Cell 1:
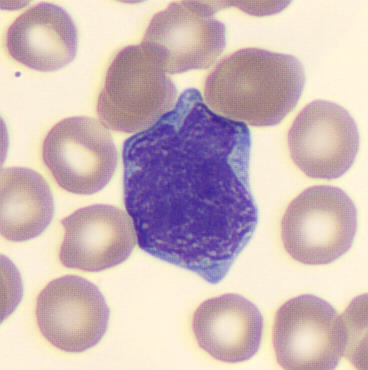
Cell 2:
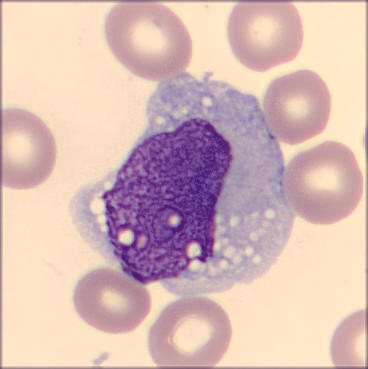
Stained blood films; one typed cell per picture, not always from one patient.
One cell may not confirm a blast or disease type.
Cell 1: mantle cell lymphoma cell
Cell 2: monoblast